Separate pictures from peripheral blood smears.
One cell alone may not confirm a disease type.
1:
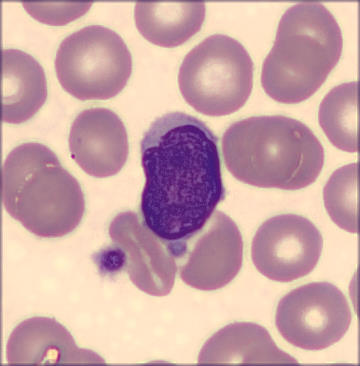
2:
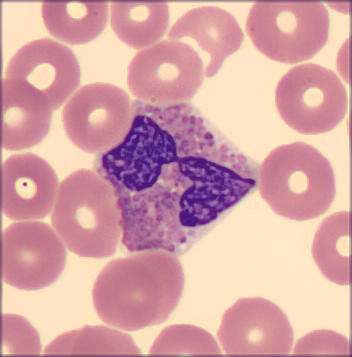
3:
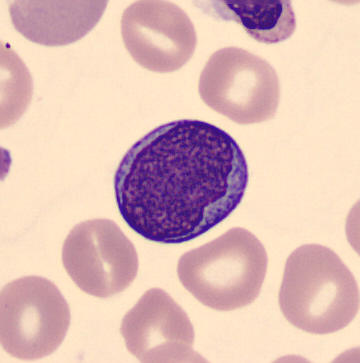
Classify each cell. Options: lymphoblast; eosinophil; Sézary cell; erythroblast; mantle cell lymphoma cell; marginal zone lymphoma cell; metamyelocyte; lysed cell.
1: Sézary cell
2: eosinophil
3: marginal zone lymphoma cell